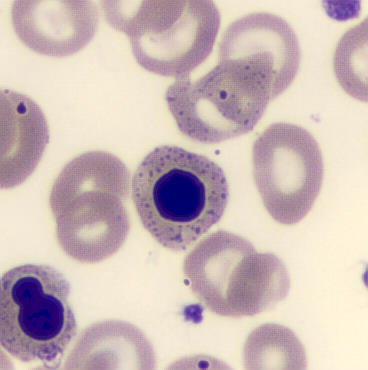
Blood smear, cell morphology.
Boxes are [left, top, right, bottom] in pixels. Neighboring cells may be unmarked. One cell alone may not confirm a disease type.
Erythroblast: [0, 262, 77, 367]
Erythroblast: [130, 142, 230, 251]